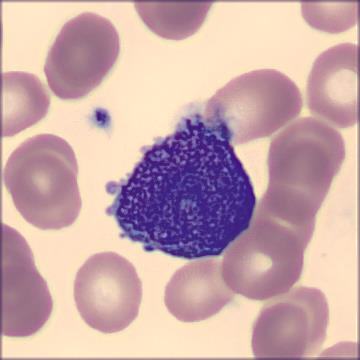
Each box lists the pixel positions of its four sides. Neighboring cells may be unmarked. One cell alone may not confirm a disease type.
Stained blood film.
left=106, top=104, right=256, bottom=261: acute promyelocytic leukemia (AML-M3) cell